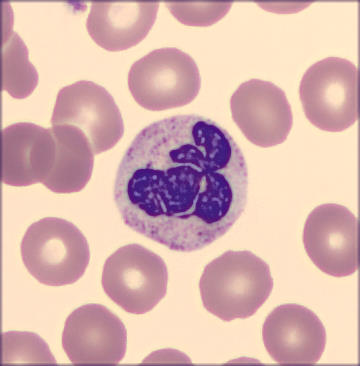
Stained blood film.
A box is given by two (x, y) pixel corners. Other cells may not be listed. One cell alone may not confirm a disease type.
(112, 113)-(250, 255): neutrophil